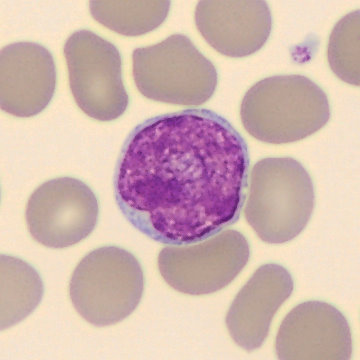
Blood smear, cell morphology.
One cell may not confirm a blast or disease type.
Chronic lymphocytic leukemia cell.